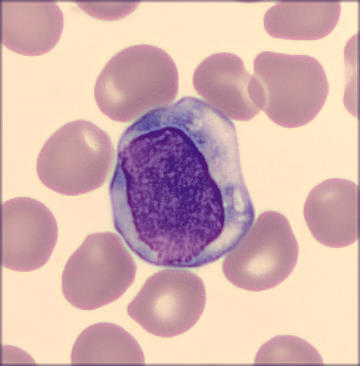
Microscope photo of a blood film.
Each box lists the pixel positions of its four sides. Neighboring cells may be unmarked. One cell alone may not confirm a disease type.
left=108, top=98, right=254, bottom=269: hyperbasophilic/activated lymphocyte